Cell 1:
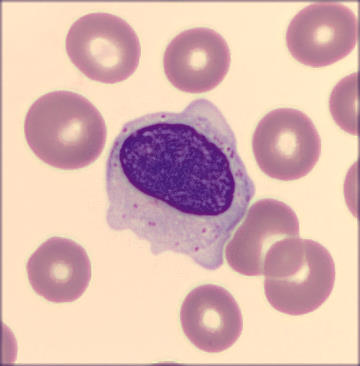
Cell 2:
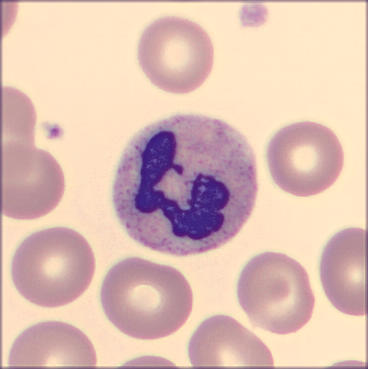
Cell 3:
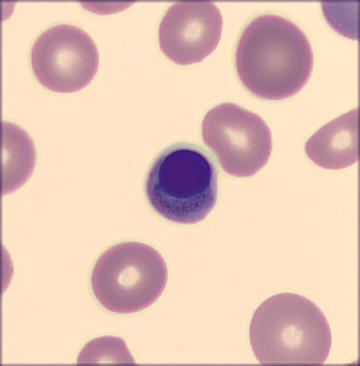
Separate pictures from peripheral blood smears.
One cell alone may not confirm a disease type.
Cell 1: large granular lymphocyte
Cell 2: neutrophil
Cell 3: erythroblast